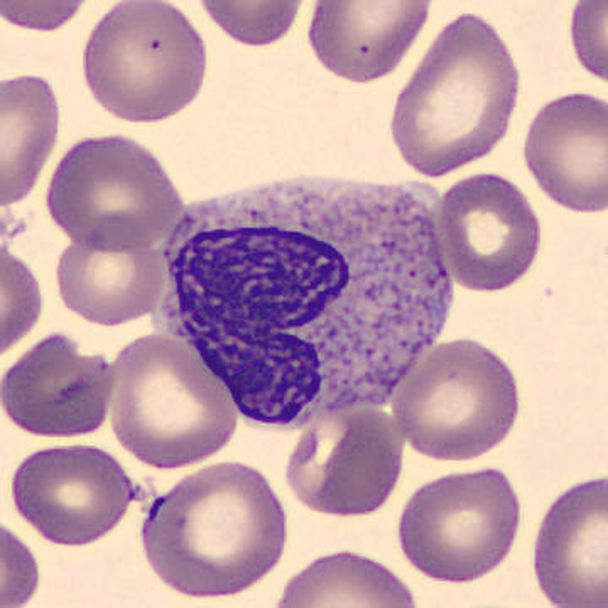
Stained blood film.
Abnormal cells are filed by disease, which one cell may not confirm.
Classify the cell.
This is a metamyelocyte.